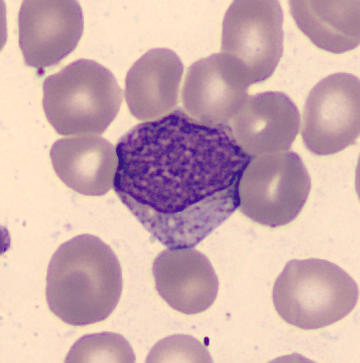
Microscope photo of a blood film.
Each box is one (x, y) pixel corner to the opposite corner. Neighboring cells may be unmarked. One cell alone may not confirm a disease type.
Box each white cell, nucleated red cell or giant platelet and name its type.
Myelocyte: (108, 107) to (249, 250)